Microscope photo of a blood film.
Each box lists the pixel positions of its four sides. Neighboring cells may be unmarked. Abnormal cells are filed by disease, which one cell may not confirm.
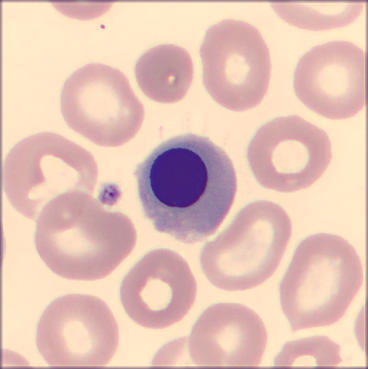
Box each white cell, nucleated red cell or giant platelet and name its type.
Erythroblast: left=135, top=133, right=236, bottom=242